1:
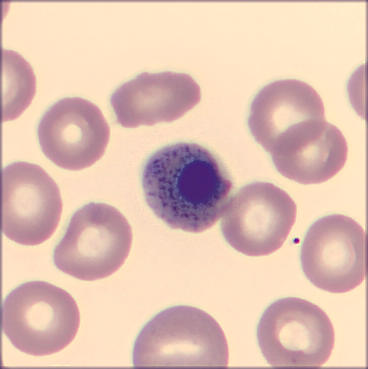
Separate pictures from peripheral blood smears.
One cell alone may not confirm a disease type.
Erythroblast.
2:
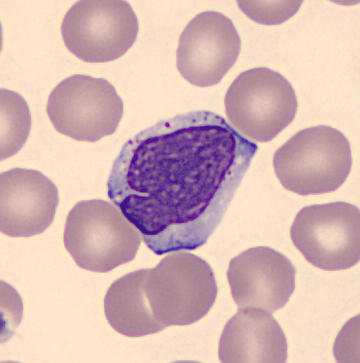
Hyperbasophilic/activated lymphocyte.